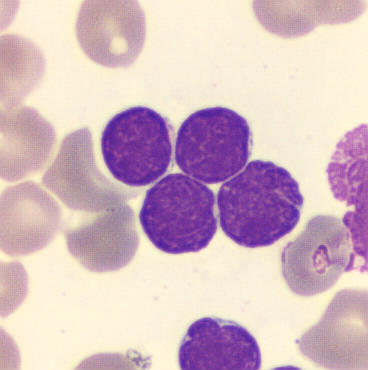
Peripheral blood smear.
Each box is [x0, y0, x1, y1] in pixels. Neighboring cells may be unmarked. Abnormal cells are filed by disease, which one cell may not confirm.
[97, 101, 172, 185]: follicular lymphoma cell
[137, 172, 218, 256]: follicular lymphoma cell
[172, 103, 254, 184]: follicular lymphoma cell
[215, 158, 306, 248]: follicular lymphoma cell
4 cells are marked: follicular lymphoma cell (4).